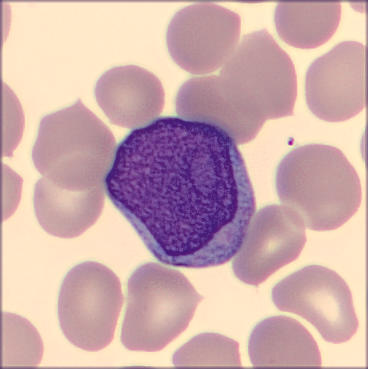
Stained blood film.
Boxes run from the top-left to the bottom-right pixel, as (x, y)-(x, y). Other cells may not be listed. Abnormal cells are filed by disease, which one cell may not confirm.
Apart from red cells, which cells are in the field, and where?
Myeloblast: (101, 116)-(256, 269)